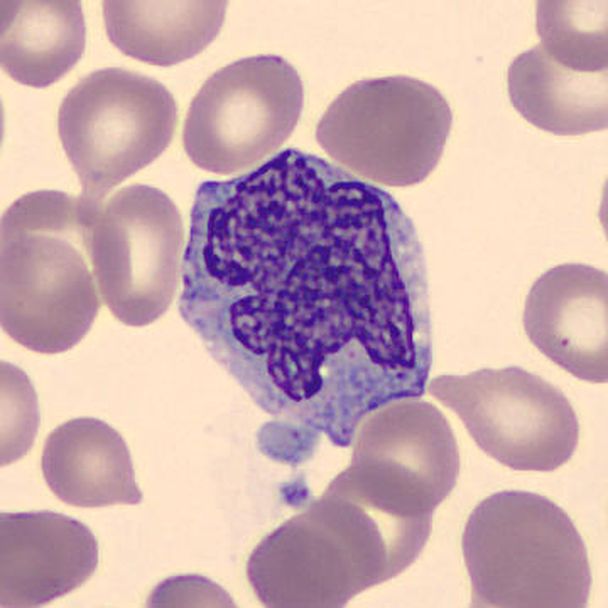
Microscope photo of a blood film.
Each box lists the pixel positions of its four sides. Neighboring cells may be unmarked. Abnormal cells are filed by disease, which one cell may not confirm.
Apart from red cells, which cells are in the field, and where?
Monocyte: left=178, top=145, right=434, bottom=446